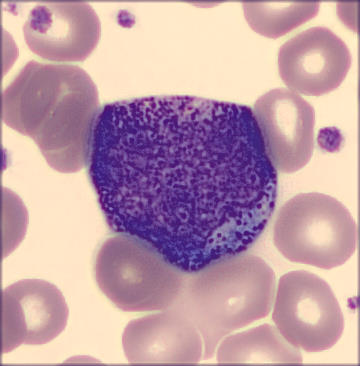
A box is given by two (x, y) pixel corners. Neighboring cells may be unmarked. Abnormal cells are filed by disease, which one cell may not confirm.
Stained blood film.
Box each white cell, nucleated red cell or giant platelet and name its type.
Promyelocyte: (86, 95)-(275, 275)